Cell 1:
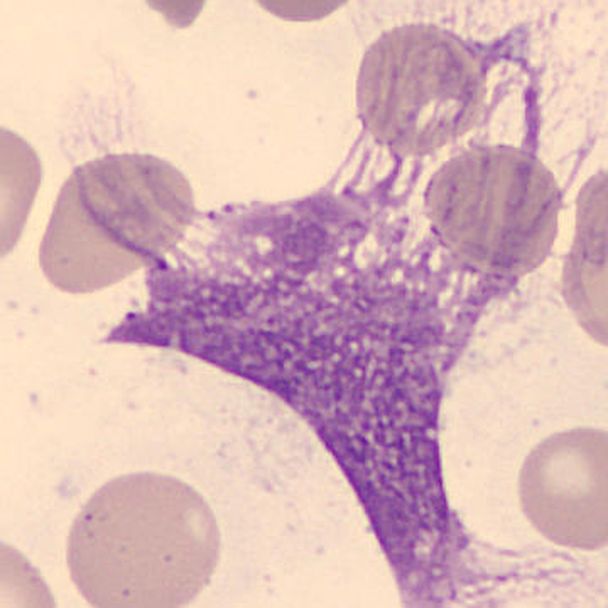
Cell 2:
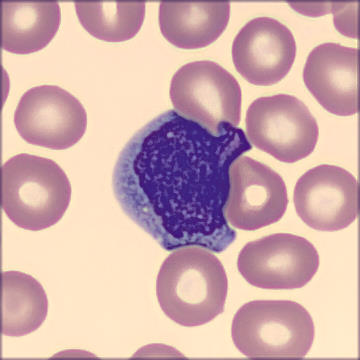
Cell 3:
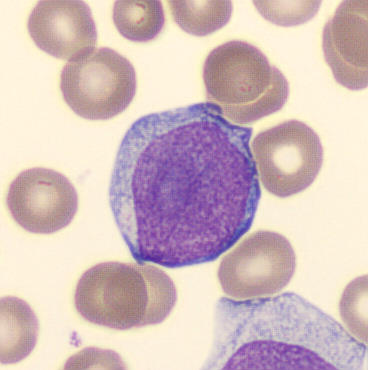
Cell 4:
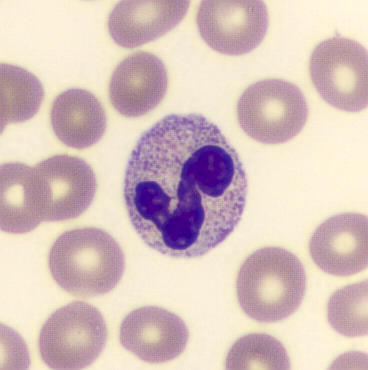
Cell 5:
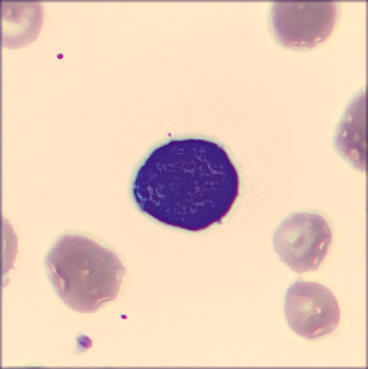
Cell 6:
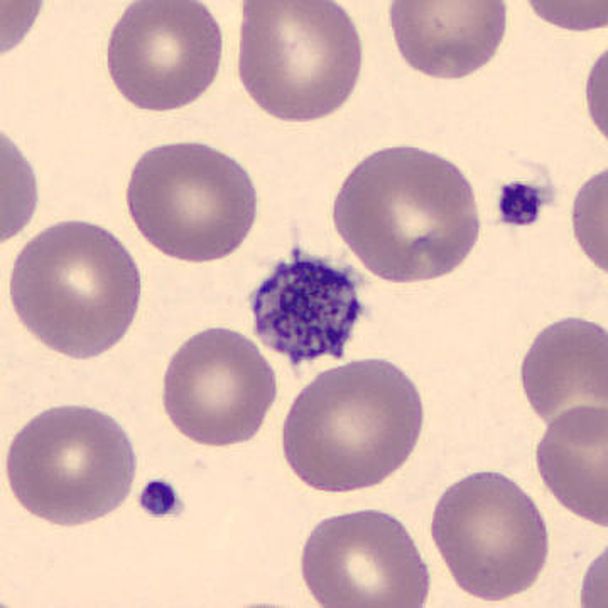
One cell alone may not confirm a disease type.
Separate pictures from peripheral blood smears.
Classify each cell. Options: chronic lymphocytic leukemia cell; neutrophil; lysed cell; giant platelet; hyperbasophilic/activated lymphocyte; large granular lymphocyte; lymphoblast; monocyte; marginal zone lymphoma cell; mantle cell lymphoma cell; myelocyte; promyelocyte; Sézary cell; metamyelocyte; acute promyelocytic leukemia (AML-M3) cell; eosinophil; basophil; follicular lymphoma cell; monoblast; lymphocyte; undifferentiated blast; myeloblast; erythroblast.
Cell 1: lysed cell
Cell 2: chronic lymphocytic leukemia cell
Cell 3: monoblast
Cell 4: neutrophil
Cell 5: lymphoblast
Cell 6: giant platelet